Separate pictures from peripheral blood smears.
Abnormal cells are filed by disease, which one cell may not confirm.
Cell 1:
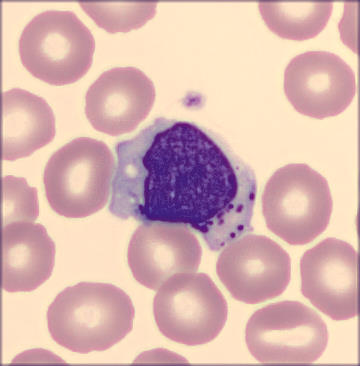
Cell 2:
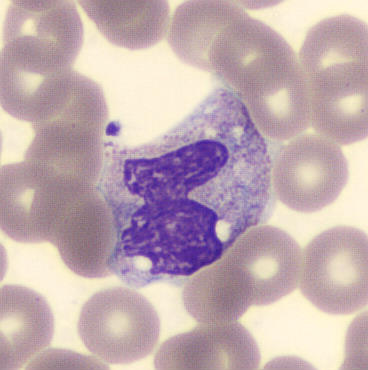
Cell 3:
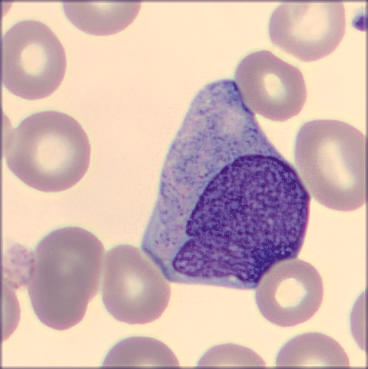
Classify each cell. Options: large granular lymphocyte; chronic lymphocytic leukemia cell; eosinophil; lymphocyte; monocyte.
Cell 1: large granular lymphocyte
Cell 2: monocyte
Cell 3: monocyte